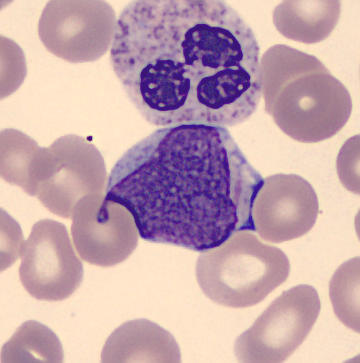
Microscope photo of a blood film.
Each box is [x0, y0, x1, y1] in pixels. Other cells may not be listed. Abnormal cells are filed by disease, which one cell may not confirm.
Myeloblast: [106, 121, 260, 252]